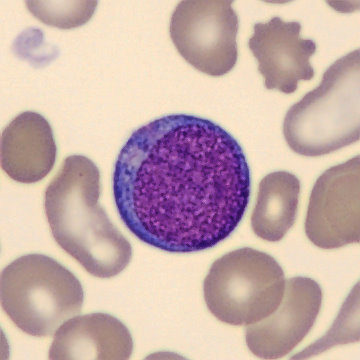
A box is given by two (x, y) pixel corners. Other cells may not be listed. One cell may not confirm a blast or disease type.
Peripheral blood smear.
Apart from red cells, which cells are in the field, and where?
Undifferentiated blast: (108, 111)-(255, 256)